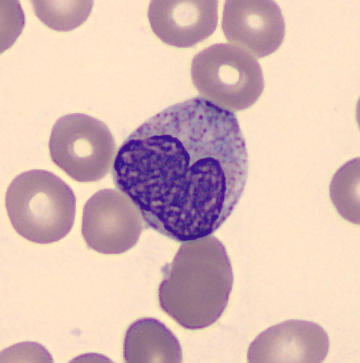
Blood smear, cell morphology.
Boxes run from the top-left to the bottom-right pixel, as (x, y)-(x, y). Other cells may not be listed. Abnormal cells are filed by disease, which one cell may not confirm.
Metamyelocyte: (111, 97)-(251, 245)